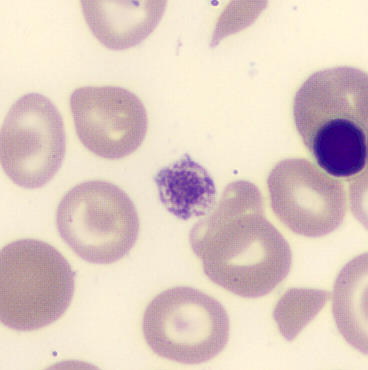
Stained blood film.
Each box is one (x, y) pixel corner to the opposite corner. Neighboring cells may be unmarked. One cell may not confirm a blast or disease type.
Giant platelet: (146, 124) to (222, 237)